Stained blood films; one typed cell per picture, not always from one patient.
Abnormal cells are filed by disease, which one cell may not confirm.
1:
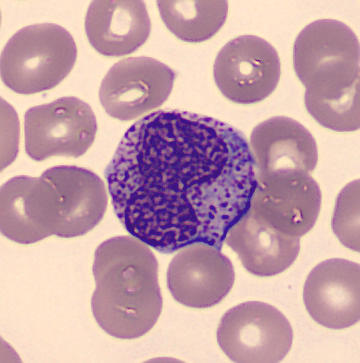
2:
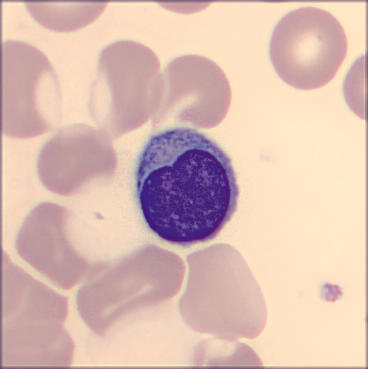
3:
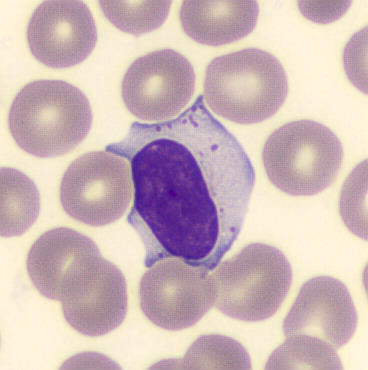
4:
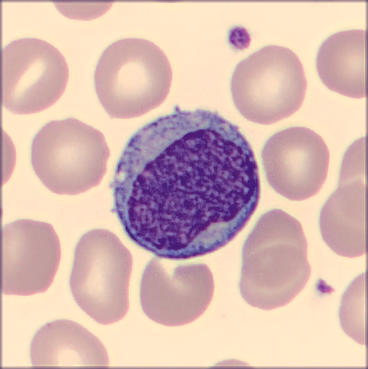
1: metamyelocyte
2: lymphocyte
3: large granular lymphocyte
4: hyperbasophilic/activated lymphocyte